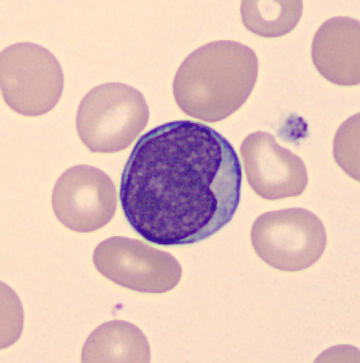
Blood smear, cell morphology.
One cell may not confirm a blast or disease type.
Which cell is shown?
The cell is a hyperbasophilic/activated lymphocyte.